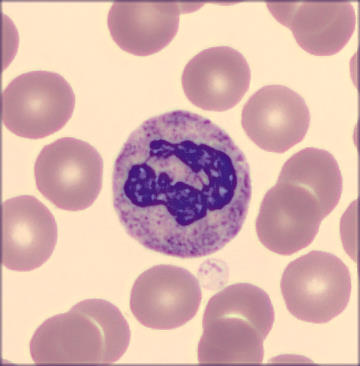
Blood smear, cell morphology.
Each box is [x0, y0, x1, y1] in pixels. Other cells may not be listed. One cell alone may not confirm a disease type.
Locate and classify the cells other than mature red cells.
Neutrophil: [110, 108, 253, 260]